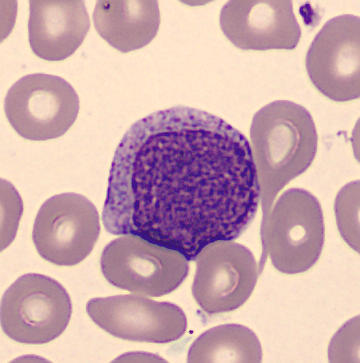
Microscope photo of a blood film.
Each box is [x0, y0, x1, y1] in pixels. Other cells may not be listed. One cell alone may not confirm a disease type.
[102, 105, 259, 261]: myelocyte